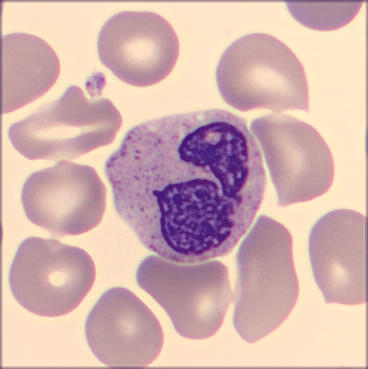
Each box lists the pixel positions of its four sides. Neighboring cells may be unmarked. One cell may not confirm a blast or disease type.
Microscope photo of a blood film.
left=105, top=107, right=266, bottom=264: neutrophil